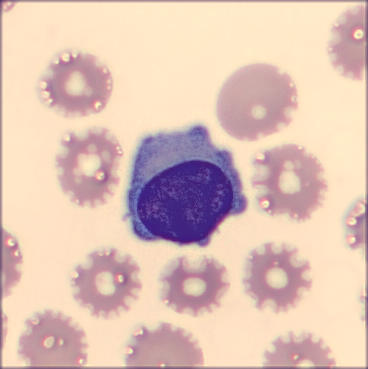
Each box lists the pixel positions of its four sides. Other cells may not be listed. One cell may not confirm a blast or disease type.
Microscope photo of a blood film.
left=122, top=123, right=244, bottom=248: lymphocyte